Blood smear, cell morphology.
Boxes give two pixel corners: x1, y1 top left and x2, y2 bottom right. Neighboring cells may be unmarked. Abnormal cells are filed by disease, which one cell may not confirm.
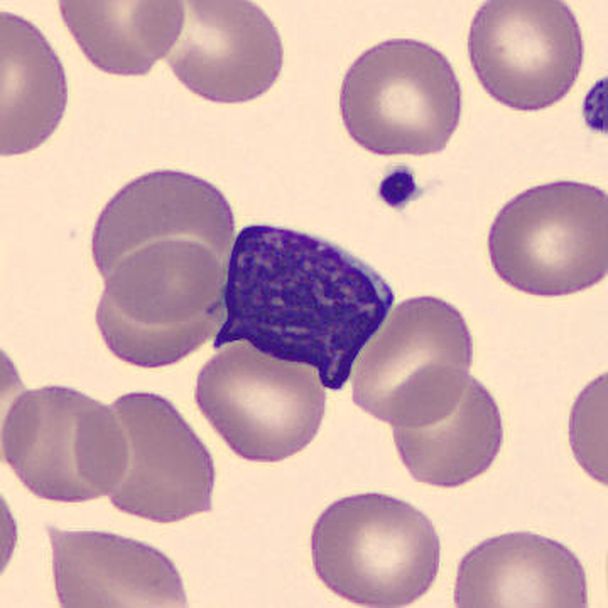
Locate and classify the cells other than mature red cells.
Chronic lymphocytic leukemia cell: x1=217 y1=222 x2=395 y2=389